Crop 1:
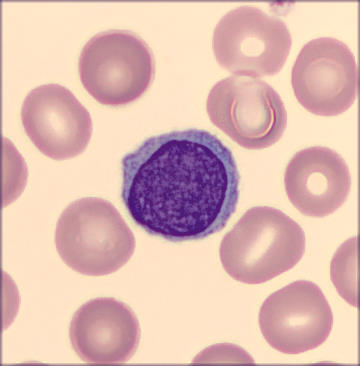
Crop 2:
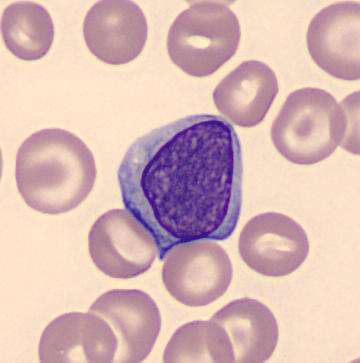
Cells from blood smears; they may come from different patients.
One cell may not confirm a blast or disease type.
Crop 1: lymphocyte
Crop 2: hyperbasophilic/activated lymphocyte